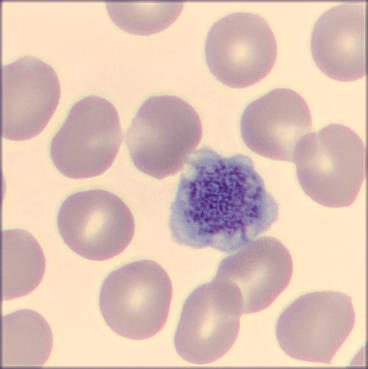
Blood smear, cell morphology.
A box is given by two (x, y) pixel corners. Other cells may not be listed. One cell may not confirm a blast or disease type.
(167, 147)-(277, 253): giant platelet